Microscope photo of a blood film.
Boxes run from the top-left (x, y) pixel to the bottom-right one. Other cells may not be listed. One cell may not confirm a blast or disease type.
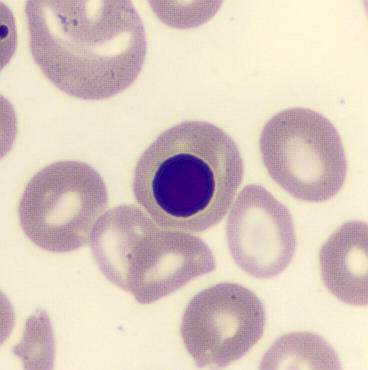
Erythroblast: (132, 117) to (243, 232)